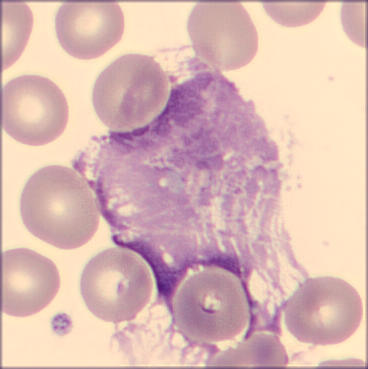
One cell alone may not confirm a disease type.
Microscope photo of a blood film.
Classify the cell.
The cell is a lysed cell.